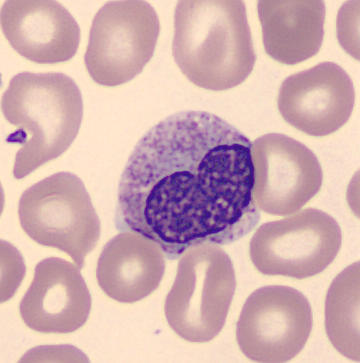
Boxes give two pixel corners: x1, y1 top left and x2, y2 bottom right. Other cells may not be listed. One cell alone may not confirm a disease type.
Microscope photo of a blood film.
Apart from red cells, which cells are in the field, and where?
Metamyelocyte: x1=114 y1=108 x2=261 y2=260